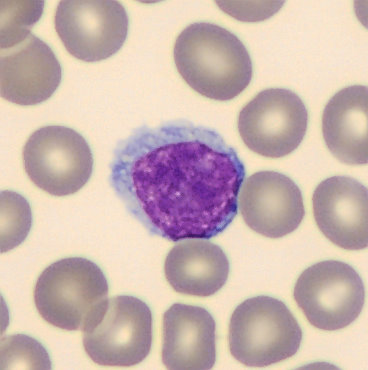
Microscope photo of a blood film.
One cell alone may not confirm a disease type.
The cell is a hyperbasophilic/activated lymphocyte.